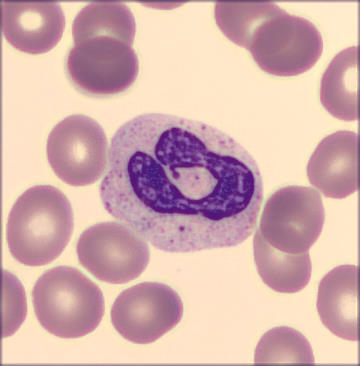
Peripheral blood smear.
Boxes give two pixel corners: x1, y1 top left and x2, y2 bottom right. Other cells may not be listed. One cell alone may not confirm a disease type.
Neutrophil: x1=100 y1=110 x2=264 y2=254